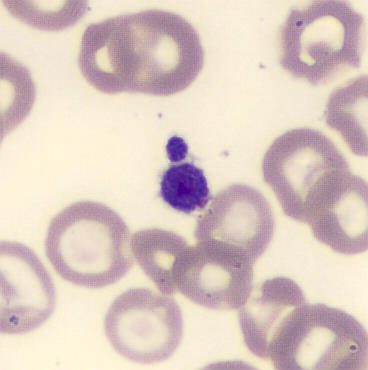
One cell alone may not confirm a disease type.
Peripheral blood smear.
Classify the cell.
Giant platelet.